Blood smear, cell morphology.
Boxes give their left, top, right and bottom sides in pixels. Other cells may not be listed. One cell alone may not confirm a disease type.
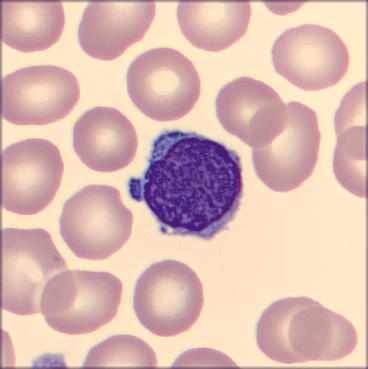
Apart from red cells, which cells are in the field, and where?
Lymphocyte: left=142, top=126, right=242, bottom=242